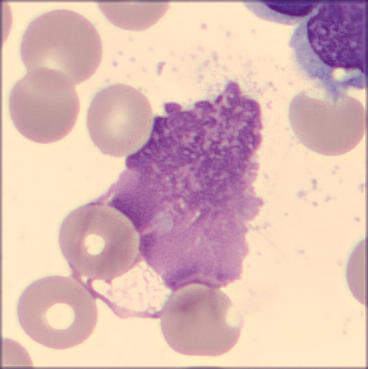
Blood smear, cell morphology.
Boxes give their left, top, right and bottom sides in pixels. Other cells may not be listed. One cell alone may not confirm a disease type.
Lysed cell: left=113, top=83, right=263, bottom=292